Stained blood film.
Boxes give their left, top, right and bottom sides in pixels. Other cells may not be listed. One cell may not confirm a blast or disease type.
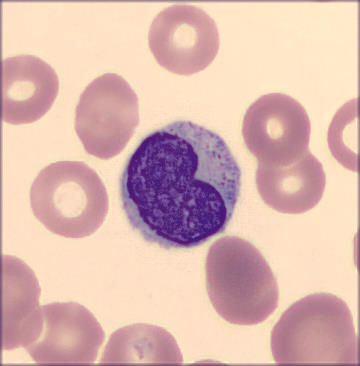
Large granular lymphocyte: left=118, top=119, right=243, bottom=250